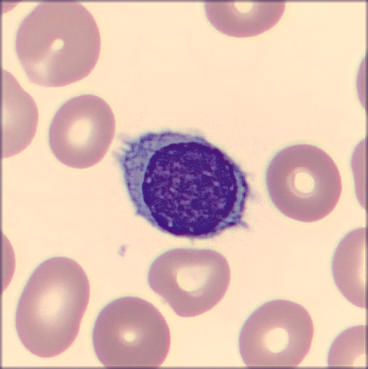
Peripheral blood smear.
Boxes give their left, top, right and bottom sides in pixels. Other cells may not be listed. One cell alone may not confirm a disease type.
Marginal zone lymphoma cell: left=118, top=125, right=249, bottom=240